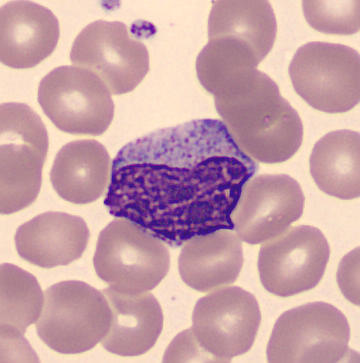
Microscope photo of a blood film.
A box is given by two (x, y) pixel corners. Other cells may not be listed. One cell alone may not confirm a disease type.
Metamyelocyte: (101, 117)-(256, 250)